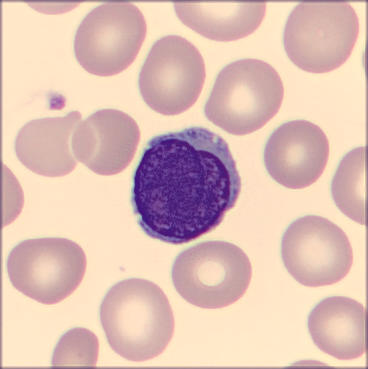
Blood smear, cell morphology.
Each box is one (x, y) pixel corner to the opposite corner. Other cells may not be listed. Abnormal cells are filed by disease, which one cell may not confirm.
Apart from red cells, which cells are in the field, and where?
Sézary cell: (129, 124) to (242, 245)